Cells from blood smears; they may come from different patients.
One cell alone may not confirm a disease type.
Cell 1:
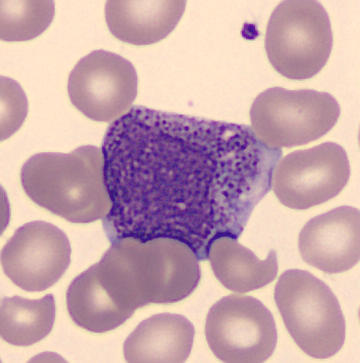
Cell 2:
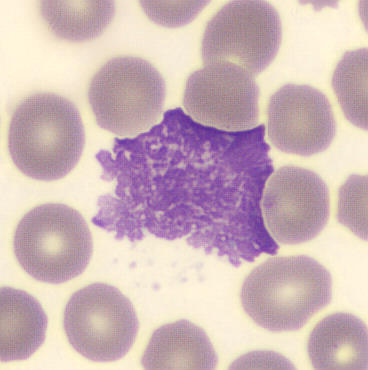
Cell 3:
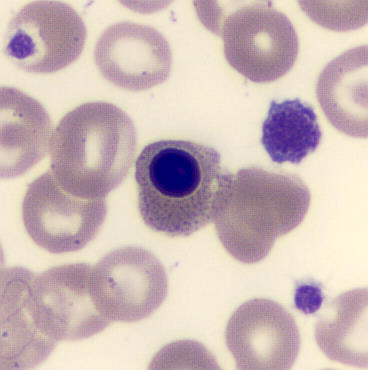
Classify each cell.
Cell 1: promyelocyte
Cell 2: lysed cell
Cell 3: erythroblast